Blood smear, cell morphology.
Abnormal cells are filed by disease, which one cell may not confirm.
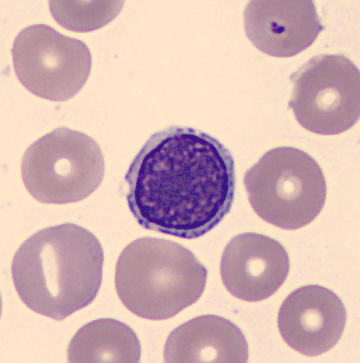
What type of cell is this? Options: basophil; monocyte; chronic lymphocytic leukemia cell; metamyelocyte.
This is a chronic lymphocytic leukemia cell.